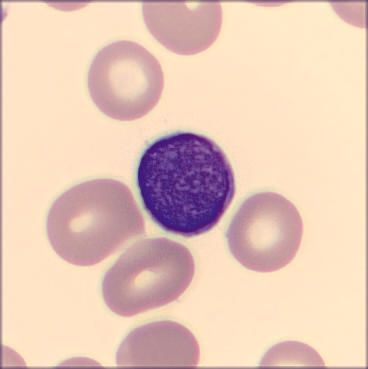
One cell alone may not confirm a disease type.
Blood smear, cell morphology.
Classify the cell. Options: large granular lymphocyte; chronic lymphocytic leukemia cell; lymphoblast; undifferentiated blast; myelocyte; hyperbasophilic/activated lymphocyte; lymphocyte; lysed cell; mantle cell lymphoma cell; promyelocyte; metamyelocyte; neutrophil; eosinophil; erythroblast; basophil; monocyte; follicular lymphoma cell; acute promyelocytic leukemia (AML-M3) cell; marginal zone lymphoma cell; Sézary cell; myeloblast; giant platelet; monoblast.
This is a lymphoblast.